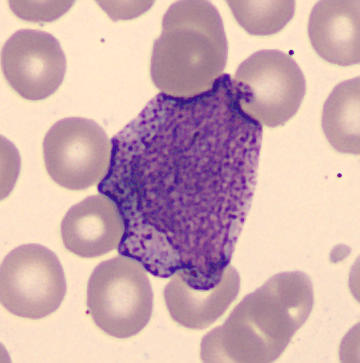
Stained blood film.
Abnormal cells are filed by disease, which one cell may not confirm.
Promyelocyte.